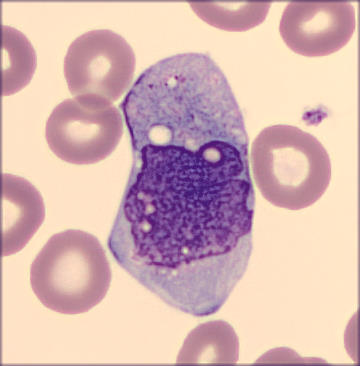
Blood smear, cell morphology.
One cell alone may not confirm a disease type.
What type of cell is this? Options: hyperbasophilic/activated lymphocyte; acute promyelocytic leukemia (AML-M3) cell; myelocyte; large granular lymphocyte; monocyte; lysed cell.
The cell is a monocyte.